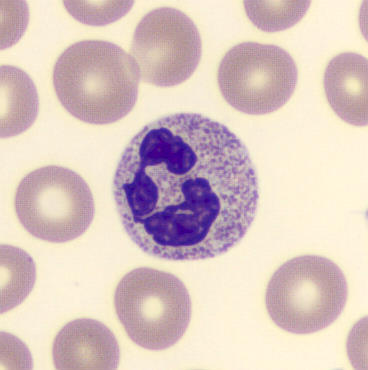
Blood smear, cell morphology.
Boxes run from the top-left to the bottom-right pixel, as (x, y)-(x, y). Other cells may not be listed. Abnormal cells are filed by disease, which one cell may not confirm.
Neutrophil: (111, 109)-(261, 264)